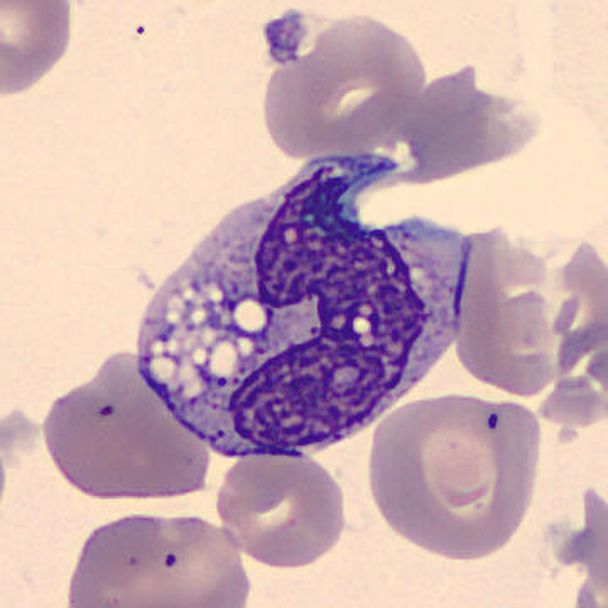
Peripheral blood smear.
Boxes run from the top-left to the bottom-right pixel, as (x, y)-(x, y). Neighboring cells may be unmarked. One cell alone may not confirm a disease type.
(138, 150)-(462, 459): monocyte